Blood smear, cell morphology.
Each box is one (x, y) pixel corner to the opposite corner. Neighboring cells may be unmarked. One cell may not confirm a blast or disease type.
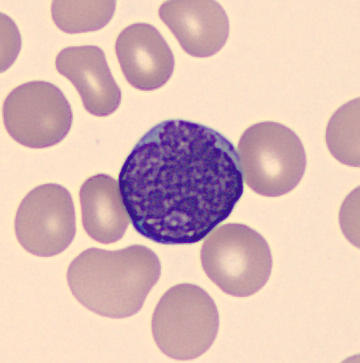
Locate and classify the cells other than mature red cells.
Lymphoblast: (117, 117) to (245, 246)